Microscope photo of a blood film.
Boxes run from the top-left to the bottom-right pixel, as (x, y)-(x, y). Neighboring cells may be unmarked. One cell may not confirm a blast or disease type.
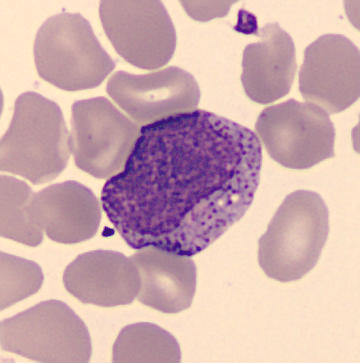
Promyelocyte: (100, 108)-(263, 257)